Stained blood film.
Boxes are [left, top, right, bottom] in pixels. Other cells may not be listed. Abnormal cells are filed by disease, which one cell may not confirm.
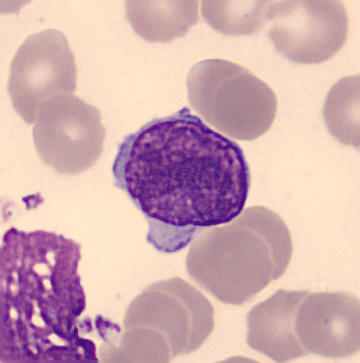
Sézary cell: [110, 105, 250, 252]